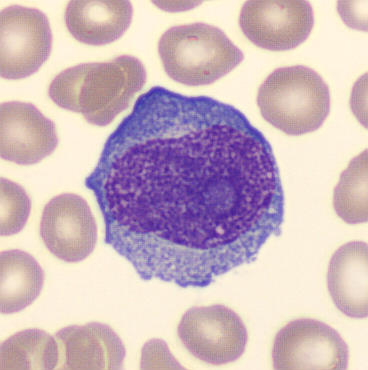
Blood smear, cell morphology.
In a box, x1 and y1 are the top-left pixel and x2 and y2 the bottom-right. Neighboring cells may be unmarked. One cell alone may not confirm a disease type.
Monoblast: x1=85 y1=82 x2=287 y2=294